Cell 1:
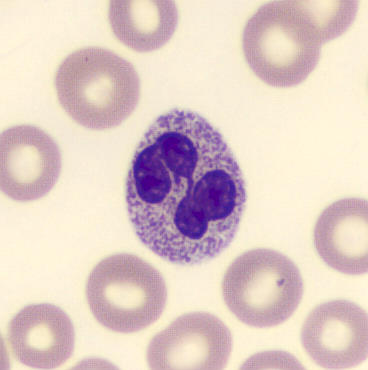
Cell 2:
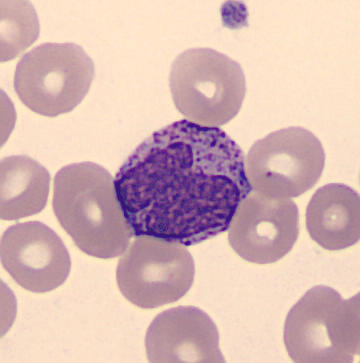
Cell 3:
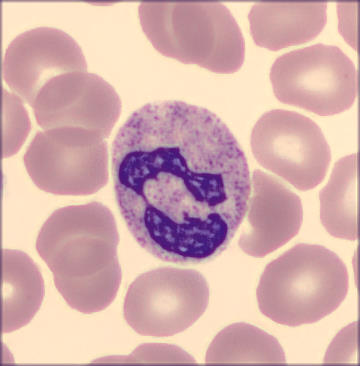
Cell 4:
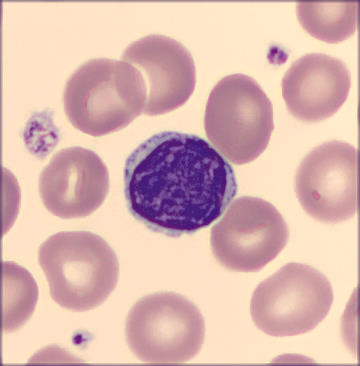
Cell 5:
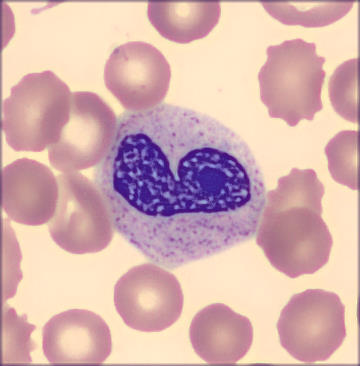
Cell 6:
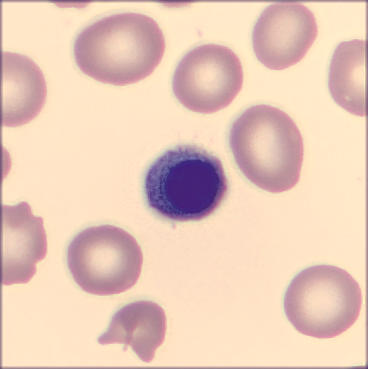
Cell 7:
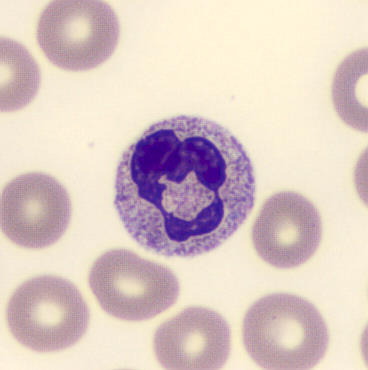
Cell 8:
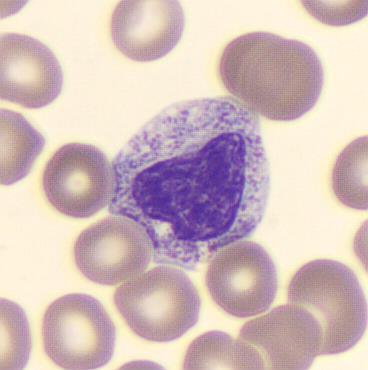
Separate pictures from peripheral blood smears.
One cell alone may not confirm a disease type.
Cell 1: neutrophil
Cell 2: metamyelocyte
Cell 3: neutrophil
Cell 4: chronic lymphocytic leukemia cell
Cell 5: neutrophil
Cell 6: erythroblast
Cell 7: neutrophil
Cell 8: metamyelocyte